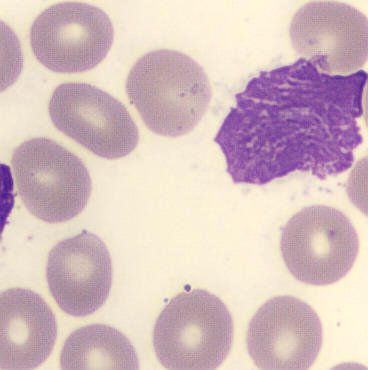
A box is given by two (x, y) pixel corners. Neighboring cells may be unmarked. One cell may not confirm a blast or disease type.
Stained blood film.
(212, 52)-(364, 187): lysed cell